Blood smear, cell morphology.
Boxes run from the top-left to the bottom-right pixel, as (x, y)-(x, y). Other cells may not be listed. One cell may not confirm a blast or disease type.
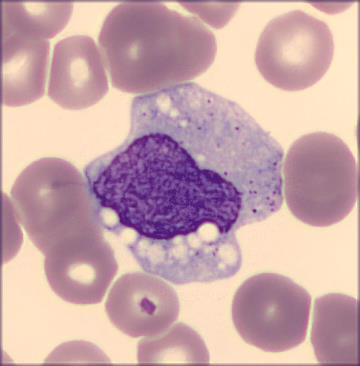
(84, 77)-(284, 288): monocyte